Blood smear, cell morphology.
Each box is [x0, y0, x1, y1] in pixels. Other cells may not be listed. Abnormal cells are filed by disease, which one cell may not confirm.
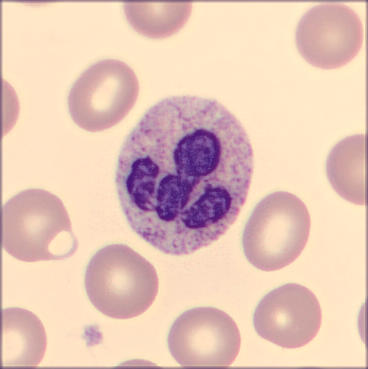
[112, 95, 255, 258]: neutrophil